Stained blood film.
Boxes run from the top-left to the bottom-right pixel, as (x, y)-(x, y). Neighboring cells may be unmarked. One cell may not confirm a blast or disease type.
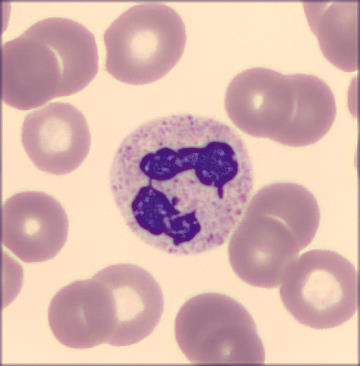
Neutrophil: (108, 113)-(253, 259)